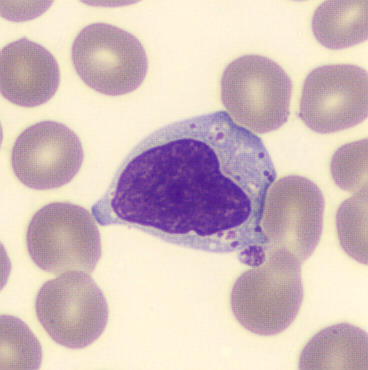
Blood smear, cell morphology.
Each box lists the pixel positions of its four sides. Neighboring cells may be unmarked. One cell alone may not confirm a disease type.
left=95, top=107, right=279, bottom=256: large granular lymphocyte